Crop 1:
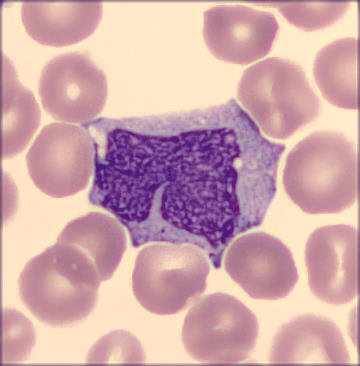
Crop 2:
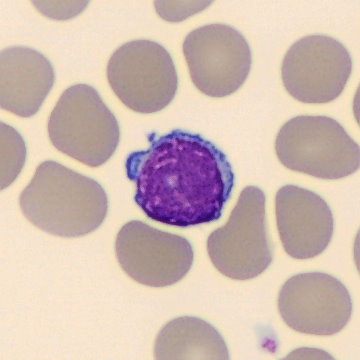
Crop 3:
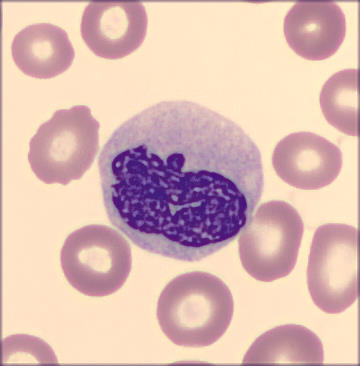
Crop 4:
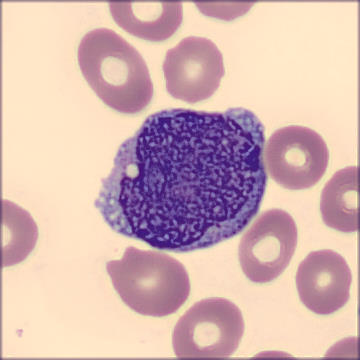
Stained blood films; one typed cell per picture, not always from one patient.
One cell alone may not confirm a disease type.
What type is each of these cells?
Crop 1: monocyte
Crop 2: lymphocyte
Crop 3: monocyte
Crop 4: acute promyelocytic leukemia (AML-M3) cell